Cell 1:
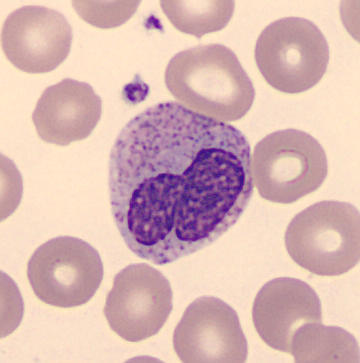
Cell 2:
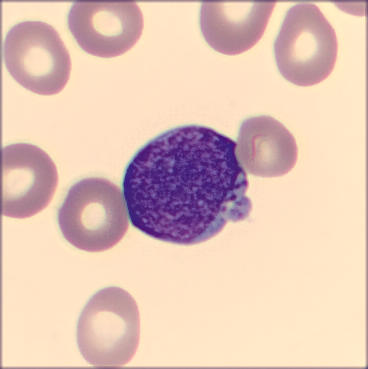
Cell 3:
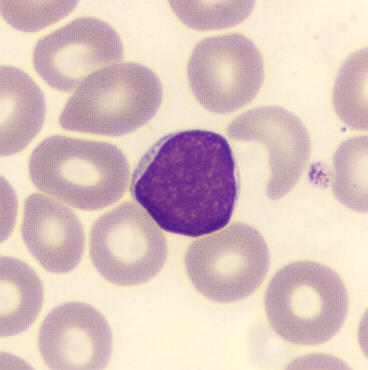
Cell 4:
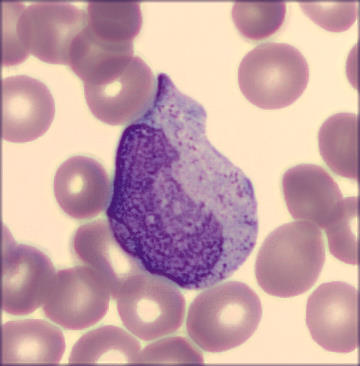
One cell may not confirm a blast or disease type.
Separate pictures from peripheral blood smears.
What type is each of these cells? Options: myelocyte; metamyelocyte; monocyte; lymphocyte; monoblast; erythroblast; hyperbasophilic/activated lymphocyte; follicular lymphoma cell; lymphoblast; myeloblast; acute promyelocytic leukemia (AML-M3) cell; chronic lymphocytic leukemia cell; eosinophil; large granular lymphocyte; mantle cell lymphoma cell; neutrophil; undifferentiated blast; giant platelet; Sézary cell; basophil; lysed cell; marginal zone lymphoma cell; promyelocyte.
Cell 1: metamyelocyte
Cell 2: lymphoblast
Cell 3: mantle cell lymphoma cell
Cell 4: myelocyte